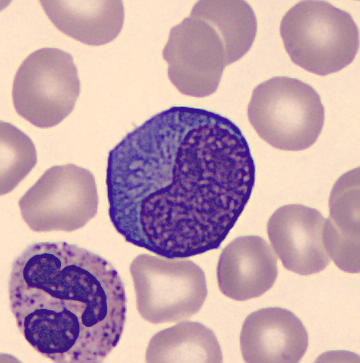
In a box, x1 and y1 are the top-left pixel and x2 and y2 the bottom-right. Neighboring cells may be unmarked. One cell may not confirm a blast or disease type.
Blood smear, cell morphology.
Hyperbasophilic/activated lymphocyte: x1=103 y1=105 x2=257 y2=259